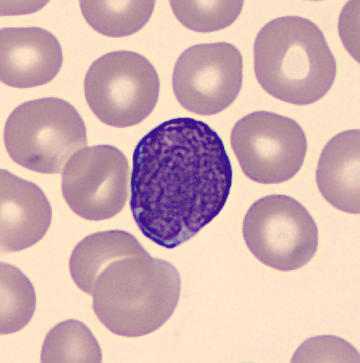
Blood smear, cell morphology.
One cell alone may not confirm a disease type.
Lymphoblast.